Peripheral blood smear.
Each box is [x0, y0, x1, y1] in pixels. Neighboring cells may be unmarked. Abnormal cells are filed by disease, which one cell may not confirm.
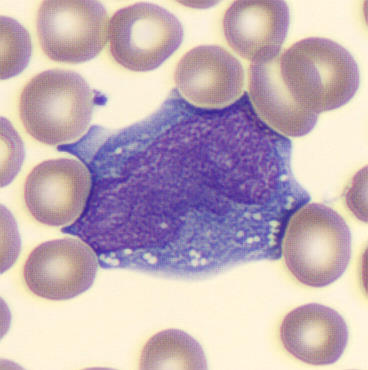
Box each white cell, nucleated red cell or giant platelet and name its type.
Monoblast: [63, 86, 311, 286]